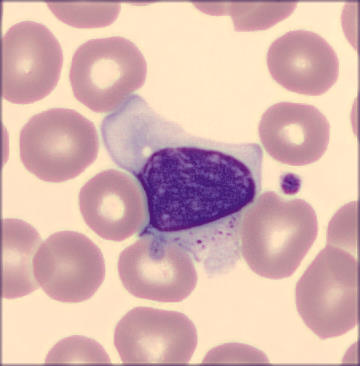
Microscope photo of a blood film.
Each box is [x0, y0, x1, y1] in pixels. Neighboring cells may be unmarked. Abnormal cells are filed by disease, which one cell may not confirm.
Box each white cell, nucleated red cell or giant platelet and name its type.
Large granular lymphocyte: [113, 109, 258, 274]